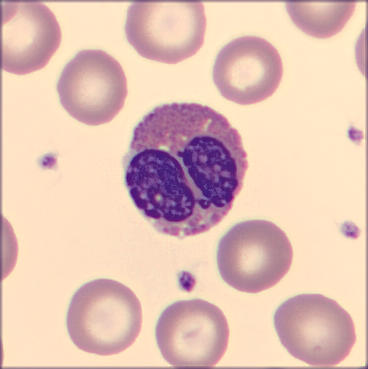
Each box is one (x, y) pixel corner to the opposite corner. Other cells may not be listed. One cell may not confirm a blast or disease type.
Microscope photo of a blood film.
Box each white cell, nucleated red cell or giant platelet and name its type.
Eosinophil: (122, 100) to (248, 239)